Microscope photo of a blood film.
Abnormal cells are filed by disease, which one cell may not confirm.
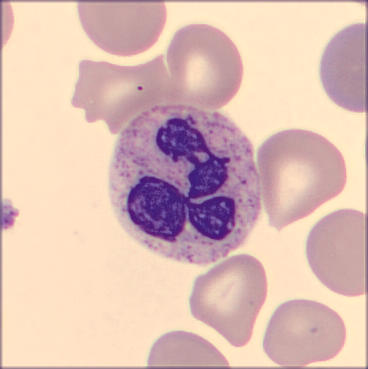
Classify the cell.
Neutrophil.